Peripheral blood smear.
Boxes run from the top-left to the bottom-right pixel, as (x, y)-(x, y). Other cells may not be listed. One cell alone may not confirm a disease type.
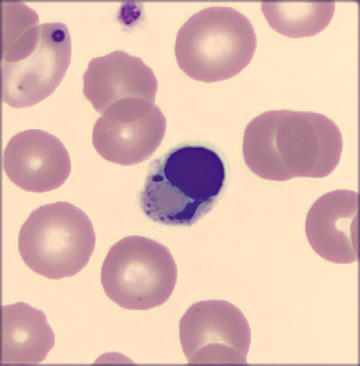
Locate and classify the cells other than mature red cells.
Erythroblast: (138, 141)-(227, 226)